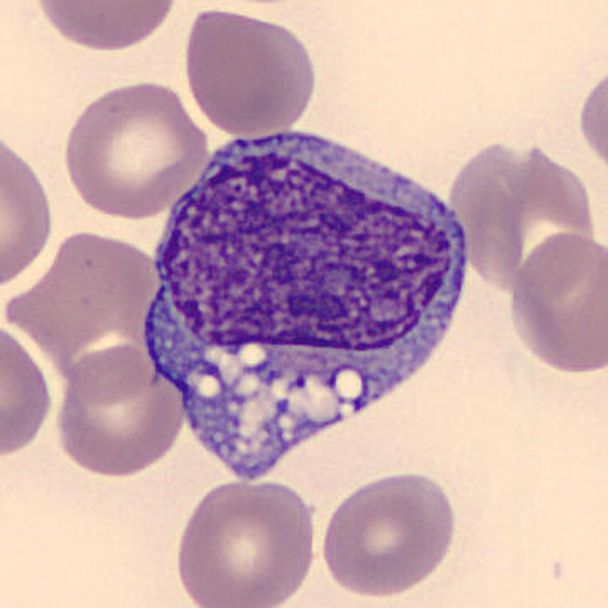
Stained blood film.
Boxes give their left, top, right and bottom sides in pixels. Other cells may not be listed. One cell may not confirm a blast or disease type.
Monoblast: left=140, top=117, right=471, bottom=481